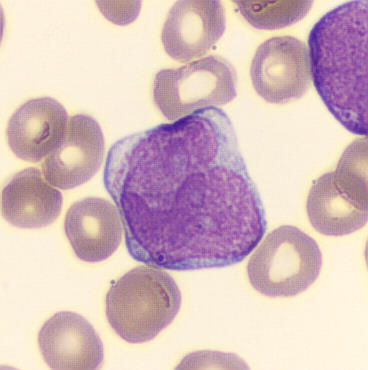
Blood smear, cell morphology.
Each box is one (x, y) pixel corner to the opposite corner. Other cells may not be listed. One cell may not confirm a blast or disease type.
(102, 103) to (271, 274): acute promyelocytic leukemia (AML-M3) cell